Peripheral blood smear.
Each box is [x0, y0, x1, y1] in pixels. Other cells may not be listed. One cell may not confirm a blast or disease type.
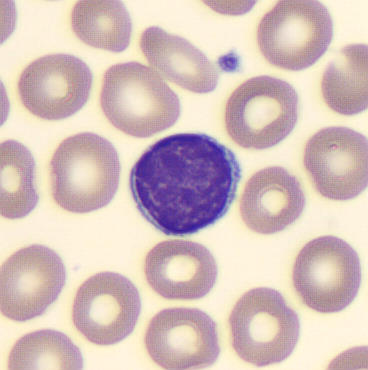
[126, 129, 243, 237]: chronic lymphocytic leukemia cell